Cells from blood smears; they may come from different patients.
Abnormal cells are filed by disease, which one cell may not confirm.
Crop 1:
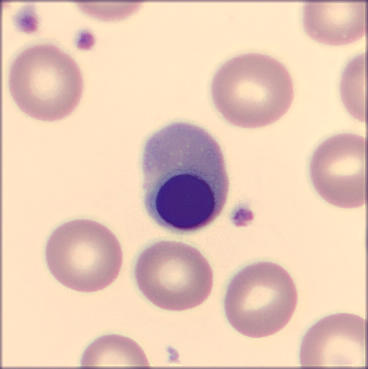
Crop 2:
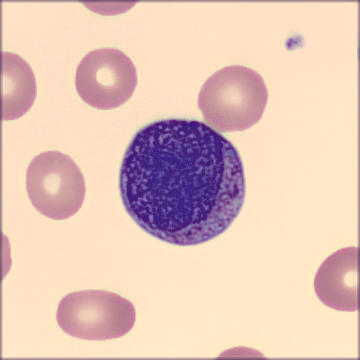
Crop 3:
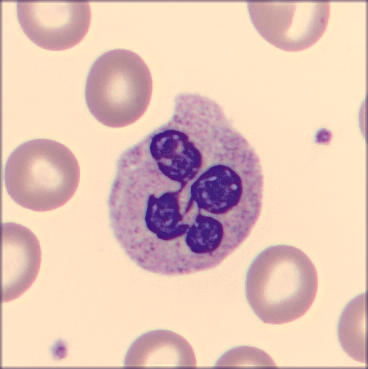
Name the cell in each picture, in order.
Crop 1: erythroblast
Crop 2: acute promyelocytic leukemia (AML-M3) cell
Crop 3: neutrophil